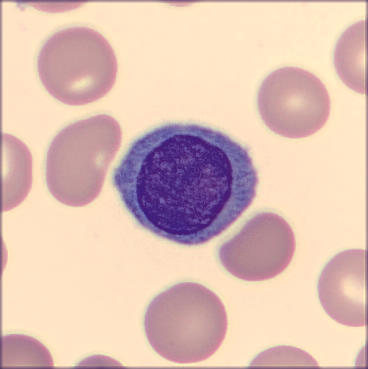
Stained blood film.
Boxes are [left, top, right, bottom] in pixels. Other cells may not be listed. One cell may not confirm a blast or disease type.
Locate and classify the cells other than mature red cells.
Lymphocyte: [113, 118, 257, 246]